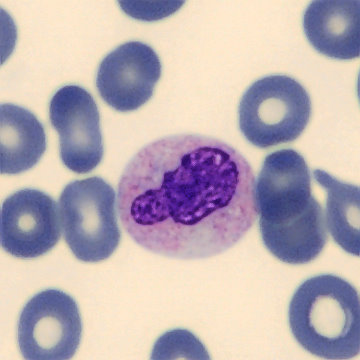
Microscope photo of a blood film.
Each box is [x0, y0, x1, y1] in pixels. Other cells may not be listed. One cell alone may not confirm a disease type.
[115, 130, 256, 262]: neutrophil